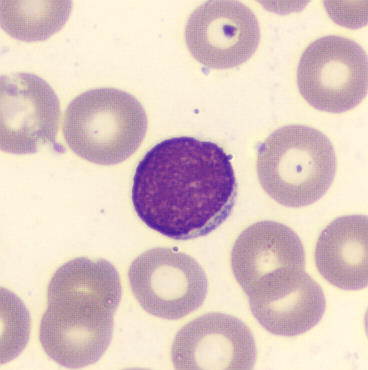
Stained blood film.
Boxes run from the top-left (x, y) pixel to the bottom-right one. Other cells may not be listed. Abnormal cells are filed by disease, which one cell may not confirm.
Lymphocyte: (129, 134) to (239, 242)